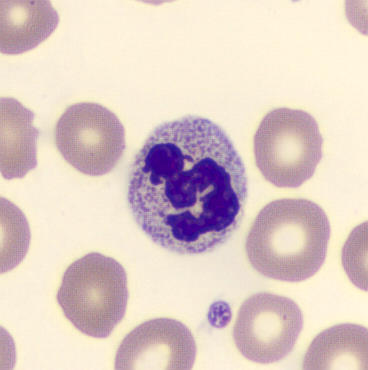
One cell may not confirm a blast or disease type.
Stained blood film.
Neutrophil.